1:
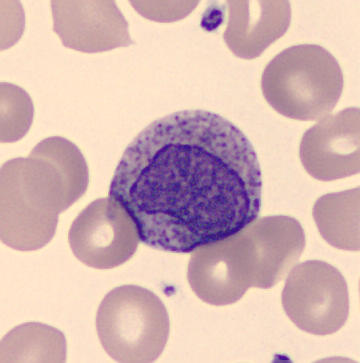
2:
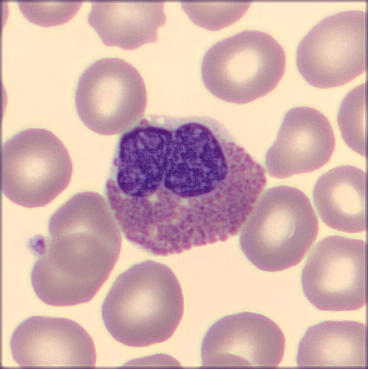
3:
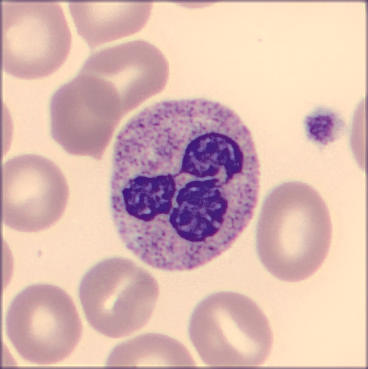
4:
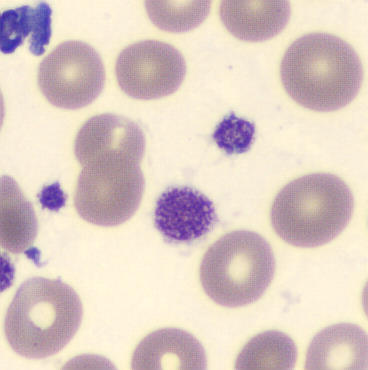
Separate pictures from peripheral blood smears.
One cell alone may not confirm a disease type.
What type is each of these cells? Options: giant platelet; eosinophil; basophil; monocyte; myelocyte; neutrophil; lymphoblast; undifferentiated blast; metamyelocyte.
1: myelocyte
2: eosinophil
3: neutrophil
4: giant platelet